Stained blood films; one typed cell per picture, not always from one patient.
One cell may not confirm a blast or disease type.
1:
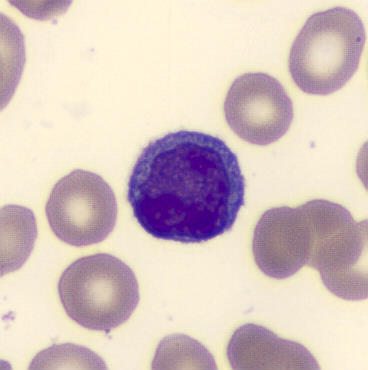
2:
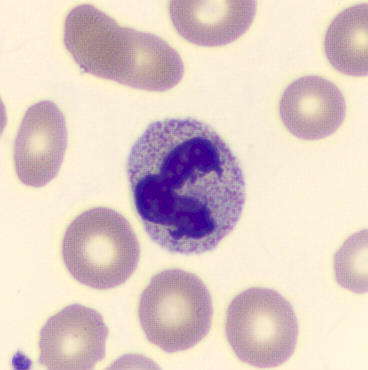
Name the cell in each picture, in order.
1: lymphocyte
2: neutrophil